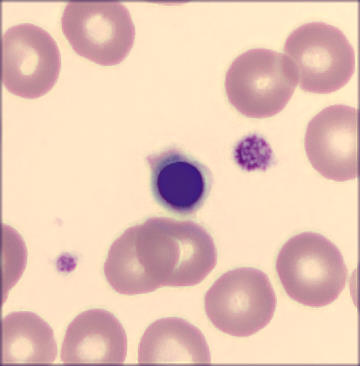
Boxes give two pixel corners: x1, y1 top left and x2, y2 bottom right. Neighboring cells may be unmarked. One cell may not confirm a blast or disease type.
Peripheral blood smear.
x1=146 y1=148 x2=210 y2=214: erythroblast